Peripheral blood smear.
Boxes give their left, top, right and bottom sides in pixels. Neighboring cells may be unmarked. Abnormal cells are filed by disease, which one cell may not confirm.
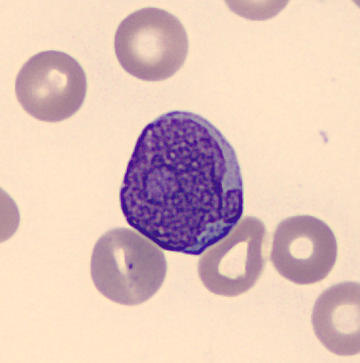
Myeloblast: left=118, top=107, right=245, bottom=255